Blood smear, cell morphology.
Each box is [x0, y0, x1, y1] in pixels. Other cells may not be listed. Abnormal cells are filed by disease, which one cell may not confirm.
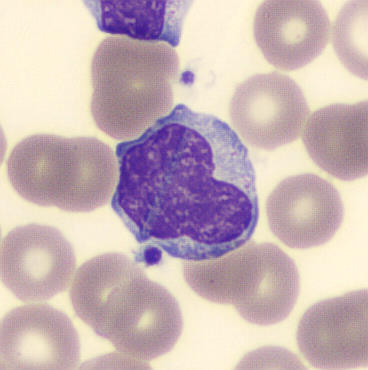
[109, 103, 260, 261]: hyperbasophilic/activated lymphocyte